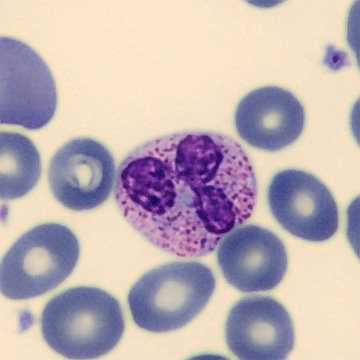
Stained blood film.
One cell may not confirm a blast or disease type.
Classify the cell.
The cell is a neutrophil.